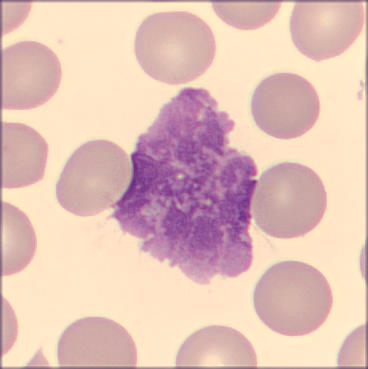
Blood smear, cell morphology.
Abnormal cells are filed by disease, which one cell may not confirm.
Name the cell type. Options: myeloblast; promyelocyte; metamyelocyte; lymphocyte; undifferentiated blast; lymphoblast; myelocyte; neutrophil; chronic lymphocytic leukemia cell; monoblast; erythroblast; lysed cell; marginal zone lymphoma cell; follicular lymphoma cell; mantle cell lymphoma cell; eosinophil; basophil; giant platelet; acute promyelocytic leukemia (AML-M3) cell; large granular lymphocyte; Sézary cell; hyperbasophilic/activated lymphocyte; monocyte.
This is a lysed cell.